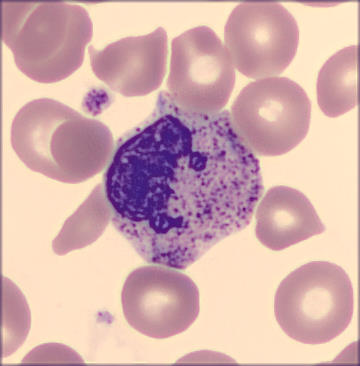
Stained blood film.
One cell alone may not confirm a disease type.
The cell is a neutrophil.